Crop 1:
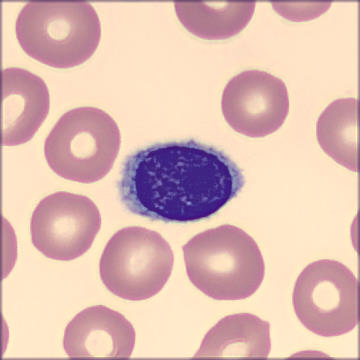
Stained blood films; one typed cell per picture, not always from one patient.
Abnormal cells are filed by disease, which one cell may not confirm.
Chronic lymphocytic leukemia cell.
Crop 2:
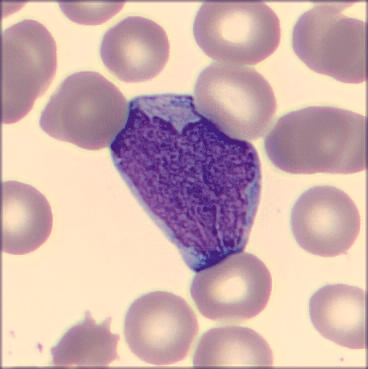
Acute promyelocytic leukemia (AML-M3) cell.
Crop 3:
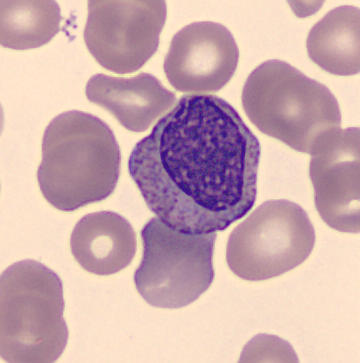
Myelocyte.